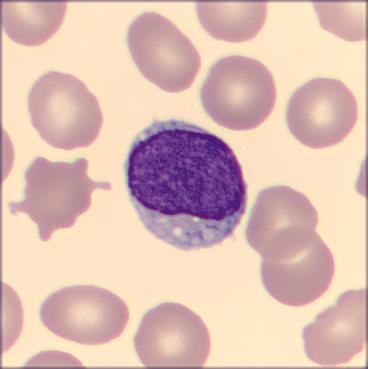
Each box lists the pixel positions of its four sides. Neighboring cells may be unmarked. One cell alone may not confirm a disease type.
Stained blood film.
Lymphocyte: left=122, top=115, right=248, bottom=251